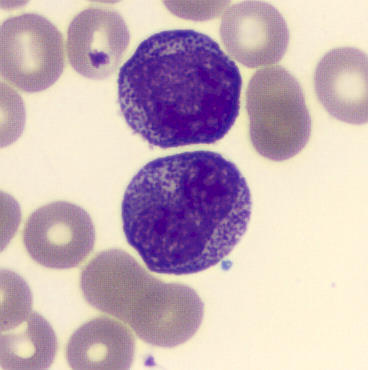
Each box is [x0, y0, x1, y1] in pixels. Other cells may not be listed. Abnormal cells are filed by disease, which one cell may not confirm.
Peripheral blood smear.
Myelocyte: [107, 14, 237, 141]
Metamyelocyte: [118, 147, 256, 278]